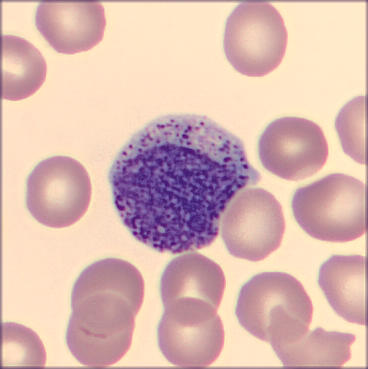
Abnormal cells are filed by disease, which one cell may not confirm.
Blood smear, cell morphology.
The cell is a myelocyte.